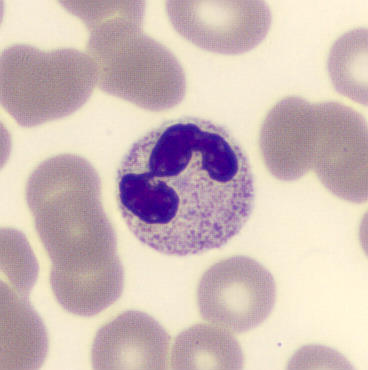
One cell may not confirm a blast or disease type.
Blood smear, cell morphology.
The cell is a neutrophil.